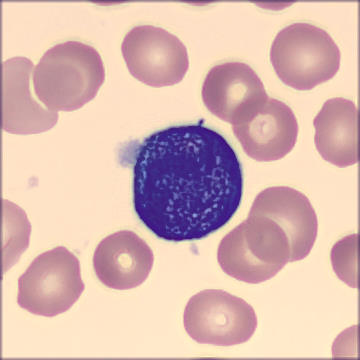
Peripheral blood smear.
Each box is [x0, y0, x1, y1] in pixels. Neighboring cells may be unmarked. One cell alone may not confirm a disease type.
[129, 120, 245, 243]: lymphoblast